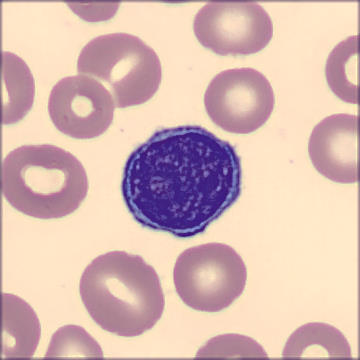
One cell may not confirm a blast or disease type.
Peripheral blood smear.
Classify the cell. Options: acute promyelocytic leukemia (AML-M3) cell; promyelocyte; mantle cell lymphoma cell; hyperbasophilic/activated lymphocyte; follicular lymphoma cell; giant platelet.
Mantle cell lymphoma cell.